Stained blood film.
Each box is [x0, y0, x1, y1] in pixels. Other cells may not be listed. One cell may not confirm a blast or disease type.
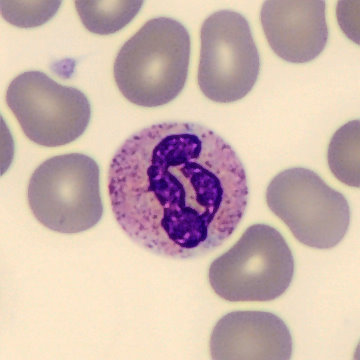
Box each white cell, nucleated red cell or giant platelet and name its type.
Neutrophil: [103, 116, 250, 262]